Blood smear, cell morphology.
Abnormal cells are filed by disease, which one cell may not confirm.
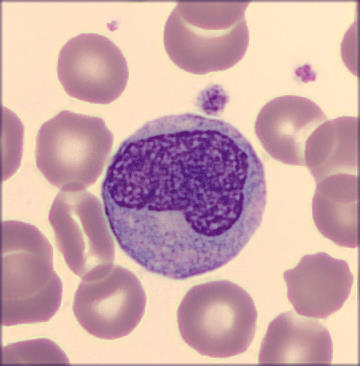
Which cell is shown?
The cell is a monocyte.